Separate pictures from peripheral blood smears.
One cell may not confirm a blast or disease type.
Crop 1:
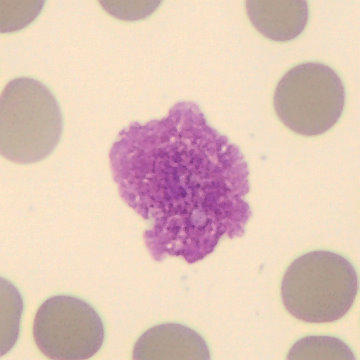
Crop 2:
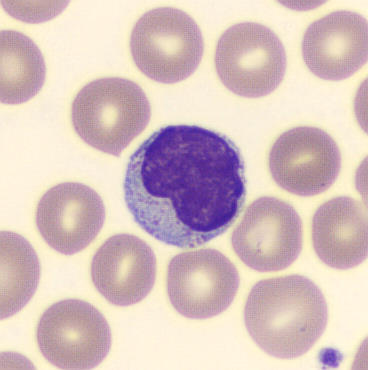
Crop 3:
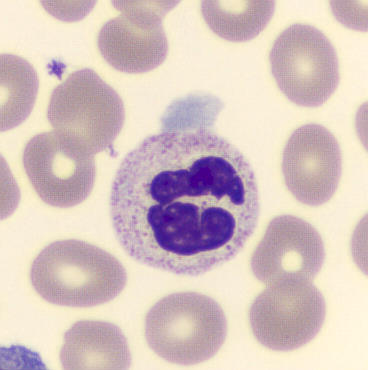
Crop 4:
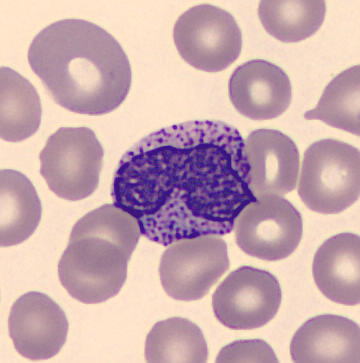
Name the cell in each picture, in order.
Crop 1: lysed cell
Crop 2: large granular lymphocyte
Crop 3: neutrophil
Crop 4: metamyelocyte